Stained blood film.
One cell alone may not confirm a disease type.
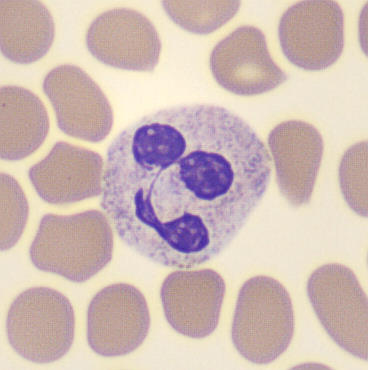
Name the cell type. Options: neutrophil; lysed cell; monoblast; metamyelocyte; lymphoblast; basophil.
This is a neutrophil.